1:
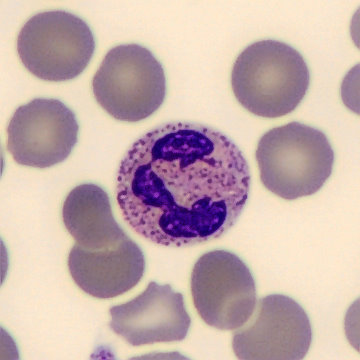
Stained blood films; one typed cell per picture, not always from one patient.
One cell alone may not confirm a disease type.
Neutrophil.
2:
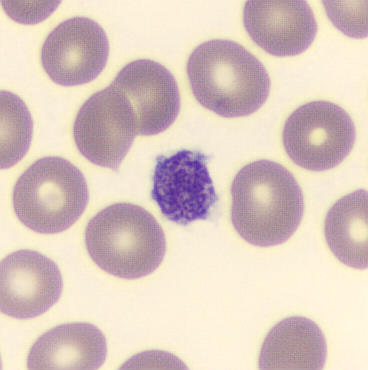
Giant platelet.
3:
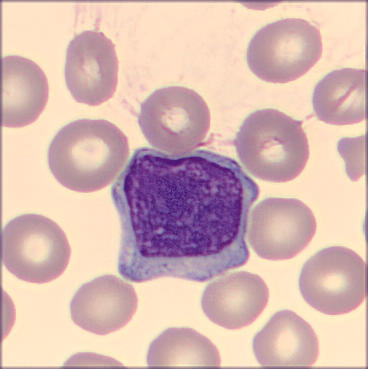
Chronic lymphocytic leukemia cell.
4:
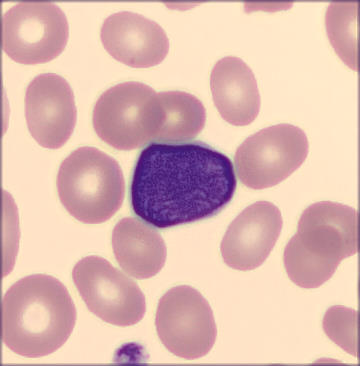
Lymphoblast.
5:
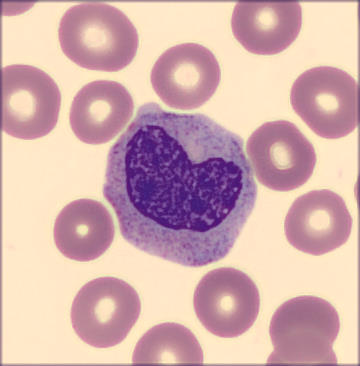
Metamyelocyte.
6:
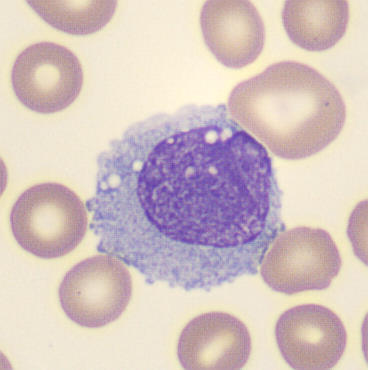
Monocyte.
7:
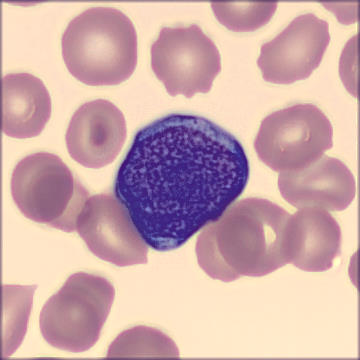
Lymphoblast.
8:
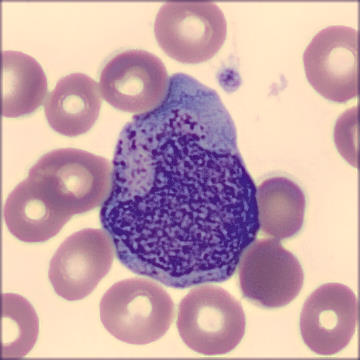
Acute promyelocytic leukemia (AML-M3) cell.